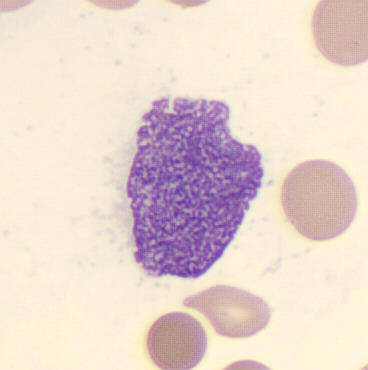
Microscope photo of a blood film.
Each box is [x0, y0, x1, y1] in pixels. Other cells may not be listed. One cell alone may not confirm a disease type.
Lysed cell: [122, 91, 265, 283]